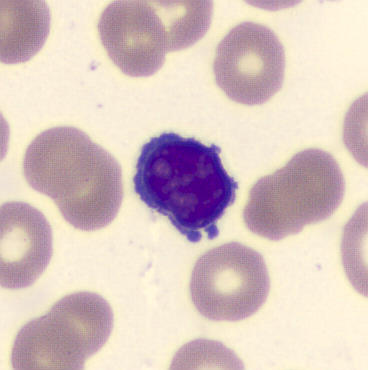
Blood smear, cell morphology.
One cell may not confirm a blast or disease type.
Classified as a lymphocyte.